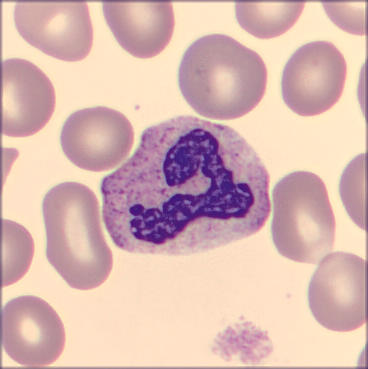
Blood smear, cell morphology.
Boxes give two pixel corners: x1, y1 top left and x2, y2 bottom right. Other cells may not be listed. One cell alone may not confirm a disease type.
Neutrophil: x1=97 y1=114 x2=272 y2=259